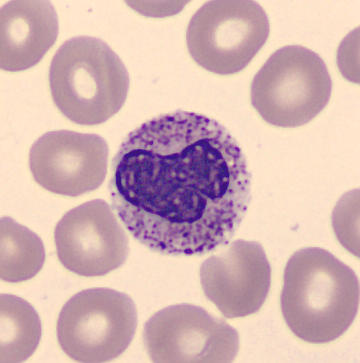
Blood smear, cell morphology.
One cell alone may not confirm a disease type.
This is a metamyelocyte.